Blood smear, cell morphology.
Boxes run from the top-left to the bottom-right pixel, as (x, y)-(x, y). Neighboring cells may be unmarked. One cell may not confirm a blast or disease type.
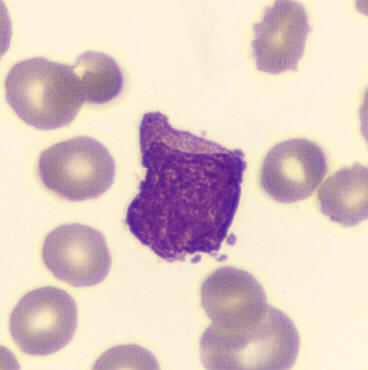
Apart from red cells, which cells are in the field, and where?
Acute promyelocytic leukemia (AML-M3) cell: (123, 114)-(249, 266)